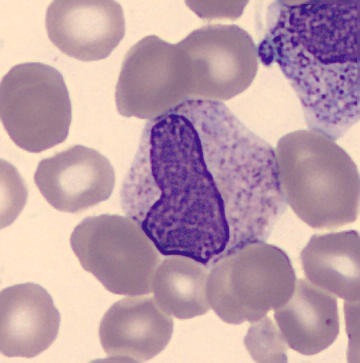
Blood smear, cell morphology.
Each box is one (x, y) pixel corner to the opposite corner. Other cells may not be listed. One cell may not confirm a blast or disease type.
(119, 96) to (282, 265): metamyelocyte